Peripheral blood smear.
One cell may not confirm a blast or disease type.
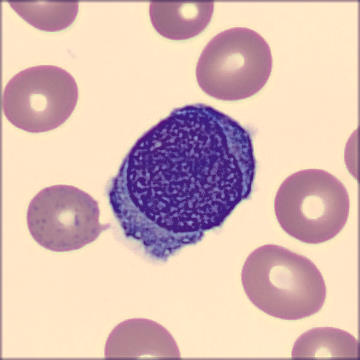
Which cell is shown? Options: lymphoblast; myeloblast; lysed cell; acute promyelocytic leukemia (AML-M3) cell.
This is an acute promyelocytic leukemia (AML-M3) cell.